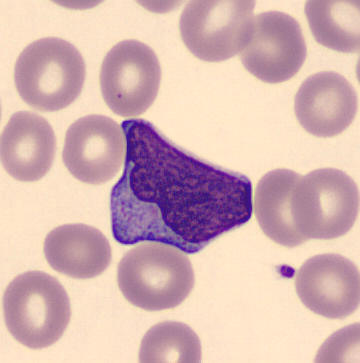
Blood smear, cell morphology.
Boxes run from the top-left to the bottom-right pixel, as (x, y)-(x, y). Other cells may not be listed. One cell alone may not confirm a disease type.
Hyperbasophilic/activated lymphocyte: (106, 118)-(252, 257)